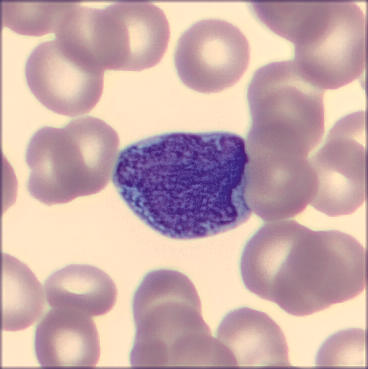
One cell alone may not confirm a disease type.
Microscope photo of a blood film.
Classified as a myeloblast.